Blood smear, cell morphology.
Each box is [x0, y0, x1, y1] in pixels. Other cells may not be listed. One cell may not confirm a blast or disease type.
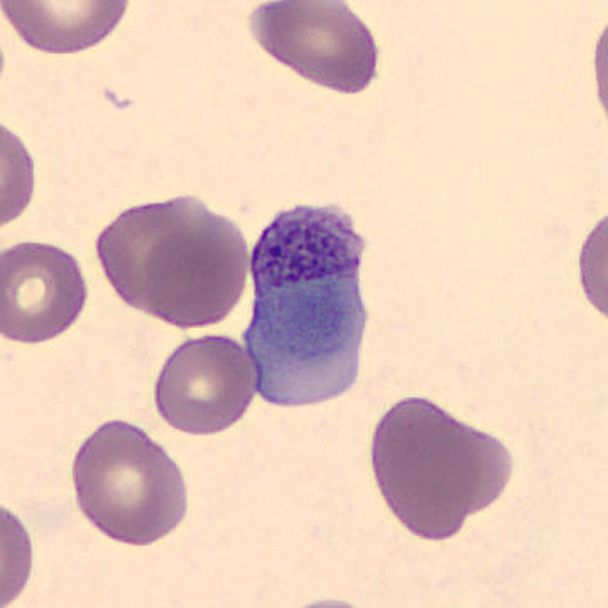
Giant platelet: [244, 202, 370, 408]